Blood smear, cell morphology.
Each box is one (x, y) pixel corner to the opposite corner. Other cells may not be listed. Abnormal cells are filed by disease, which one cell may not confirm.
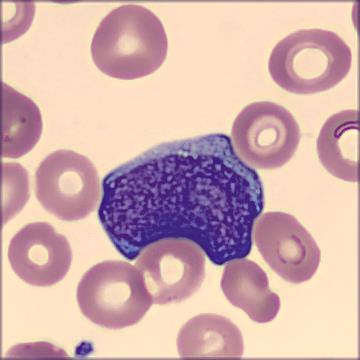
(96, 131) to (263, 268): undifferentiated blast